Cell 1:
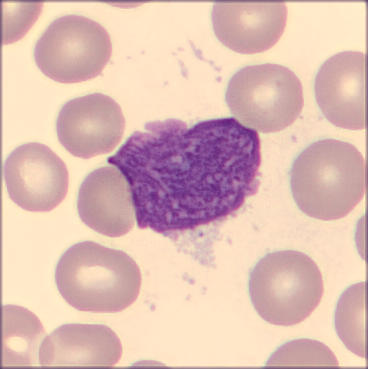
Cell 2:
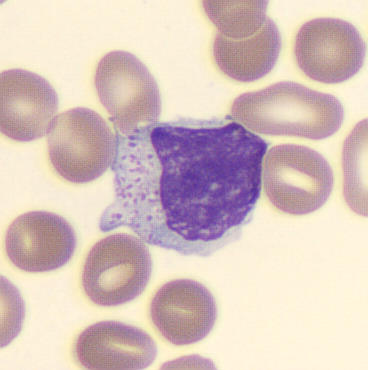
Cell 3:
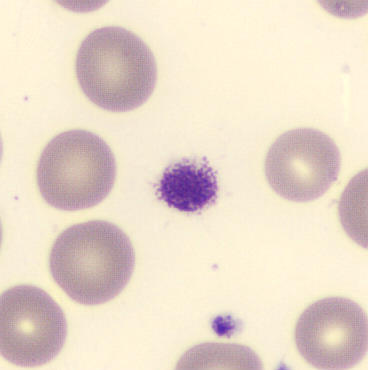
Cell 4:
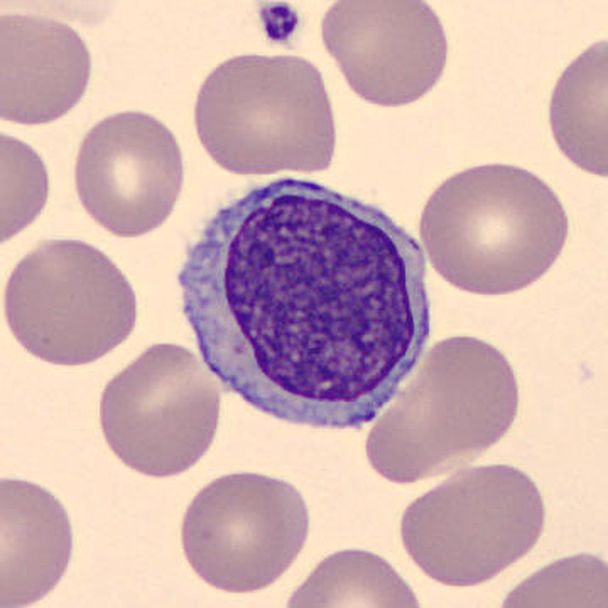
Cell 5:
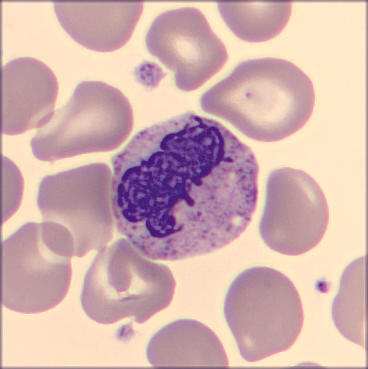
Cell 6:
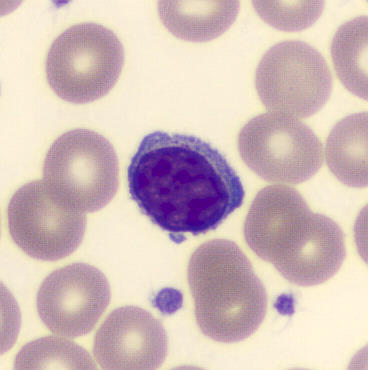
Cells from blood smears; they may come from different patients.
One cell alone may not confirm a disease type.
Cell 1: lysed cell
Cell 2: large granular lymphocyte
Cell 3: giant platelet
Cell 4: marginal zone lymphoma cell
Cell 5: neutrophil
Cell 6: lymphocyte